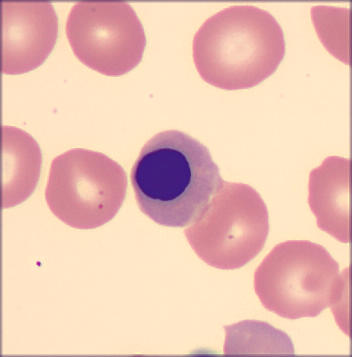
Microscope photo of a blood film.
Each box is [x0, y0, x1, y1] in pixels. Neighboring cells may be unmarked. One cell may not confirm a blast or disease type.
[131, 129, 219, 225]: erythroblast